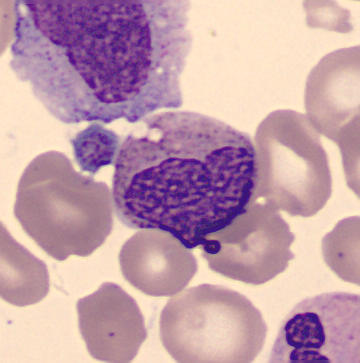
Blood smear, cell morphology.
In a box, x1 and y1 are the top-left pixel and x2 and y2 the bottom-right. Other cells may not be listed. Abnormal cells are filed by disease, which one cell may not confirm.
x1=112 y1=108 x2=260 y2=251: metamyelocyte